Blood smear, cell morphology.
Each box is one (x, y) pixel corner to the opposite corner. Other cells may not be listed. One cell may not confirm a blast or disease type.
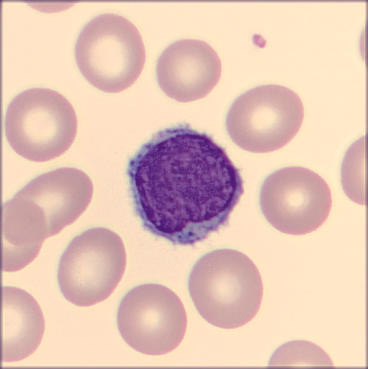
(125, 123) to (243, 247): marginal zone lymphoma cell